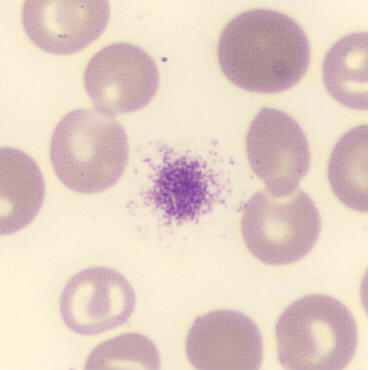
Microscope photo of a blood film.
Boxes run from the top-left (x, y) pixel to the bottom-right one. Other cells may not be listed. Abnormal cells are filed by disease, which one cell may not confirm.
Giant platelet: (131, 134) to (230, 238)